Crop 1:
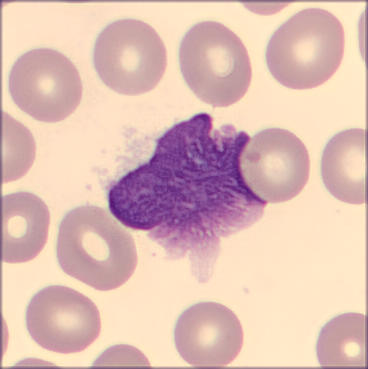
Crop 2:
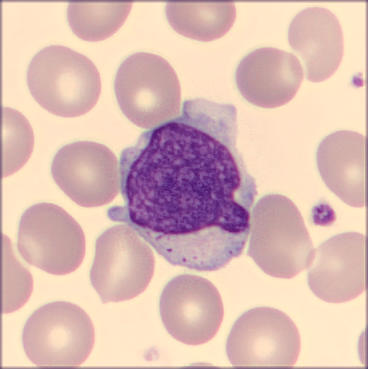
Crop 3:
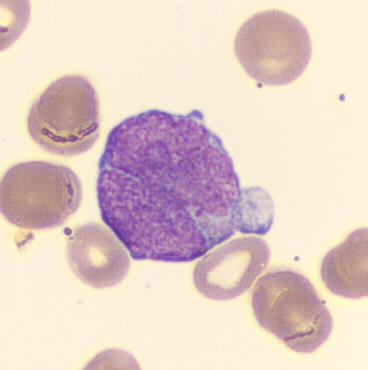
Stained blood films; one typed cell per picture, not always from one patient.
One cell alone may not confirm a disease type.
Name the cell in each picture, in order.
Crop 1: lysed cell
Crop 2: large granular lymphocyte
Crop 3: acute promyelocytic leukemia (AML-M3) cell